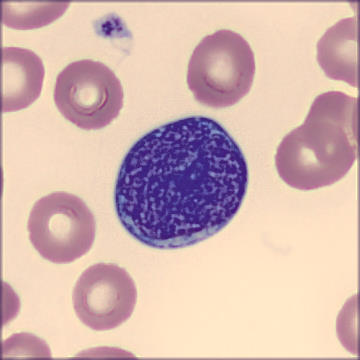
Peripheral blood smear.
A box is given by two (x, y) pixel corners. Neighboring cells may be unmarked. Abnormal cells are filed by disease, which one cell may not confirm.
(111, 114)-(251, 253): undifferentiated blast